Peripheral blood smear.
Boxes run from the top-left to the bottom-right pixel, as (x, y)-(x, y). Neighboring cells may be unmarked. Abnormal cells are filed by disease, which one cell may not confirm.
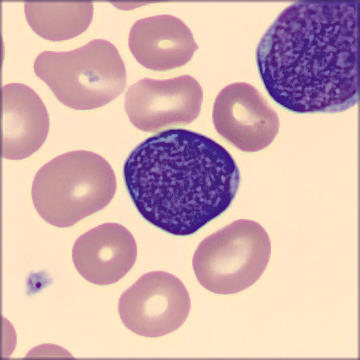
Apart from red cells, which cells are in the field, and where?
Undifferentiated blast: (123, 127)-(241, 236)
Undifferentiated blast: (255, 0)-(359, 115)